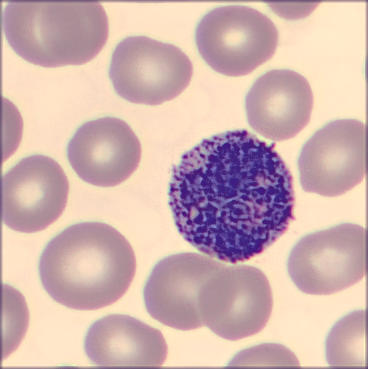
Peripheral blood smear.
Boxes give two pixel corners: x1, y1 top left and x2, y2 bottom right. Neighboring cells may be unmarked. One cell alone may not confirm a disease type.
x1=166 y1=126 x2=294 y2=262: basophil